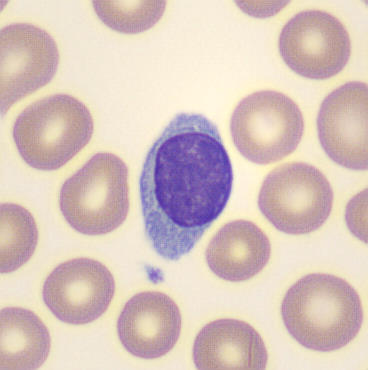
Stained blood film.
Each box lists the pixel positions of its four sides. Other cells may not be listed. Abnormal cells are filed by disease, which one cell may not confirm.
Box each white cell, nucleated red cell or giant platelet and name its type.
Chronic lymphocytic leukemia cell: left=134, top=106, right=236, bottom=259